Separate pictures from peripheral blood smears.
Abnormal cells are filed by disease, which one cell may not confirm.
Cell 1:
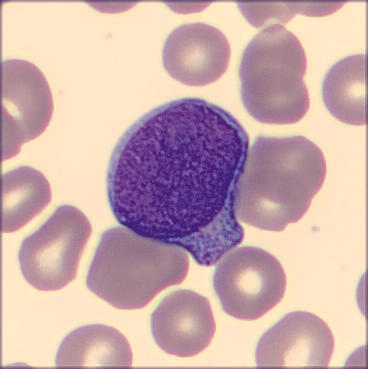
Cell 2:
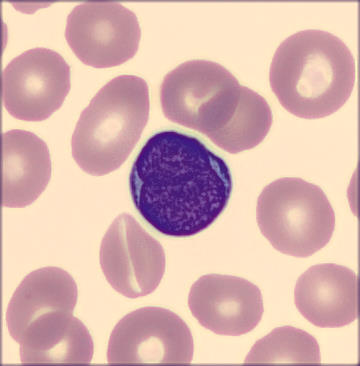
Cell 1: myeloblast
Cell 2: follicular lymphoma cell